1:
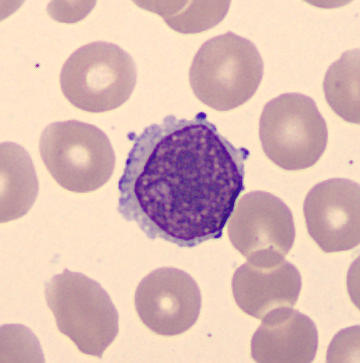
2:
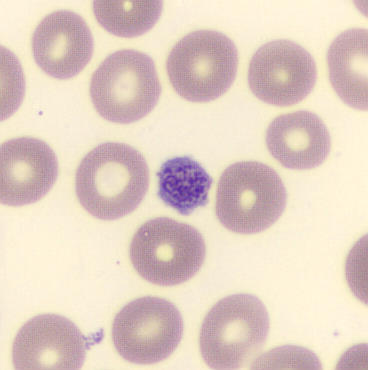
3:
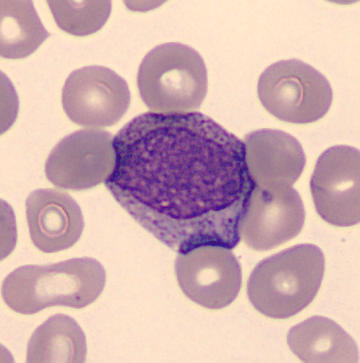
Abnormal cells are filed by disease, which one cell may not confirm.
Stained blood films; one typed cell per picture, not always from one patient.
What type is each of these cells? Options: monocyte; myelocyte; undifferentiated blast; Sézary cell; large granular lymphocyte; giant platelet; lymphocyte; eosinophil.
1: lymphocyte
2: giant platelet
3: myelocyte